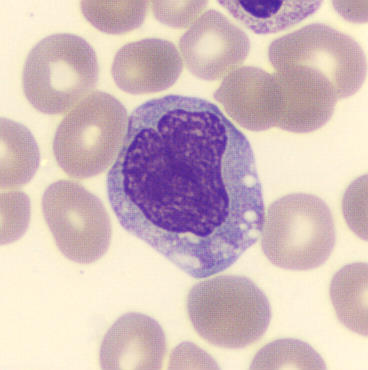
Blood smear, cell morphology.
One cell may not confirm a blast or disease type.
Classified as a monocyte.